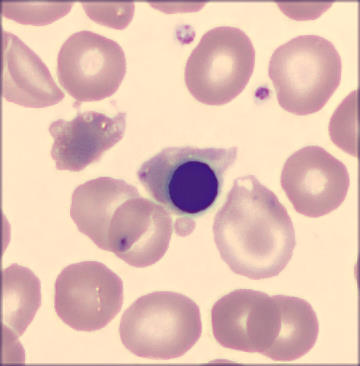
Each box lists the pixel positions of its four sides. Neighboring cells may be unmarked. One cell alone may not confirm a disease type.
Microscope photo of a blood film.
Erythroblast: left=135, top=144, right=234, bottom=213